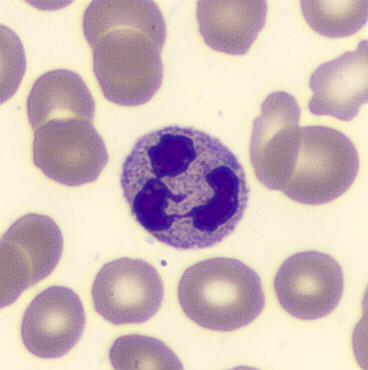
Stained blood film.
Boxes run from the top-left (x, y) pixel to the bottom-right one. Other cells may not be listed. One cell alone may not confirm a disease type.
Neutrophil: (118, 122) to (253, 254)